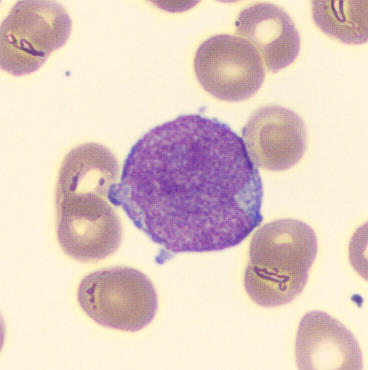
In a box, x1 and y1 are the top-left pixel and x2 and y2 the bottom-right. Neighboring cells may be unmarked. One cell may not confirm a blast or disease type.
Blood smear, cell morphology.
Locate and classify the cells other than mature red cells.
Acute promyelocytic leukemia (AML-M3) cell: x1=110 y1=111 x2=267 y2=259